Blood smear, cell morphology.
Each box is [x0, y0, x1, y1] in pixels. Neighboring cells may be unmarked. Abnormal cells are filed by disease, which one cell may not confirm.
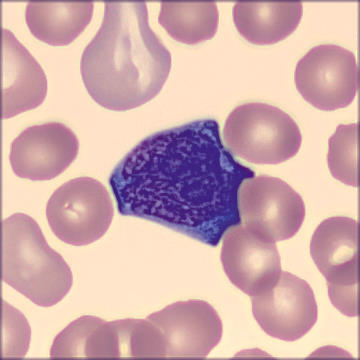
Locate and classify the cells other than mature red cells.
Lymphoblast: [106, 117, 252, 247]